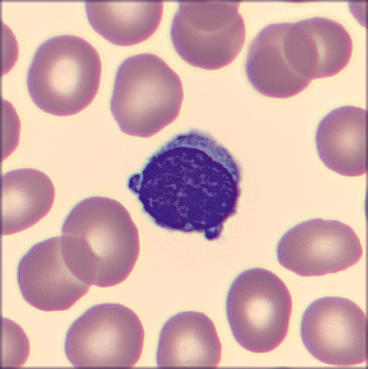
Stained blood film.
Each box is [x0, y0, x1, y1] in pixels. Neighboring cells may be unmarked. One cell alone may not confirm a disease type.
[127, 127, 243, 238]: lymphocyte